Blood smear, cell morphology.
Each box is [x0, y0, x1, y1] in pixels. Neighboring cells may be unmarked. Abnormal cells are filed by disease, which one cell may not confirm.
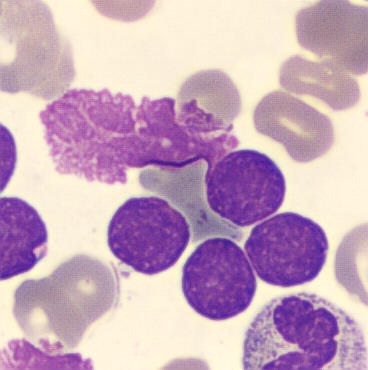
6 cells are marked: follicular lymphoma cell (4), lysed cell (1) and neutrophil (1).
[19, 75, 201, 193]: lysed cell
[106, 191, 190, 274]: follicular lymphoma cell
[178, 227, 253, 316]: follicular lymphoma cell
[199, 134, 279, 207]: follicular lymphoma cell
[235, 197, 351, 282]: follicular lymphoma cell
[236, 306, 364, 370]: neutrophil